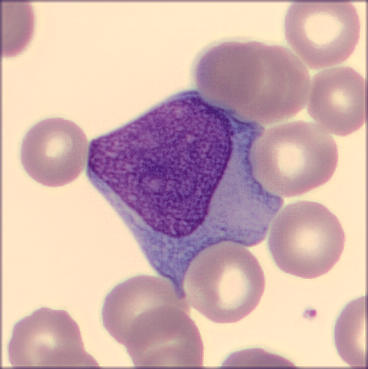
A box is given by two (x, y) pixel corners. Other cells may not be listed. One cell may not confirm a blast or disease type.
Peripheral blood smear.
Myeloblast: (85, 88)-(278, 288)